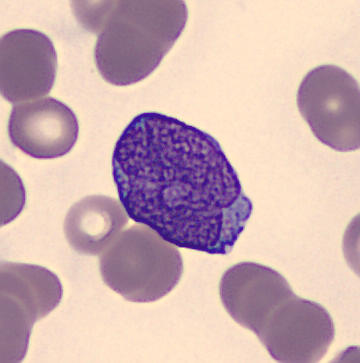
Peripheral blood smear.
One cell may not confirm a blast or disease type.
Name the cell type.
Lymphoblast.